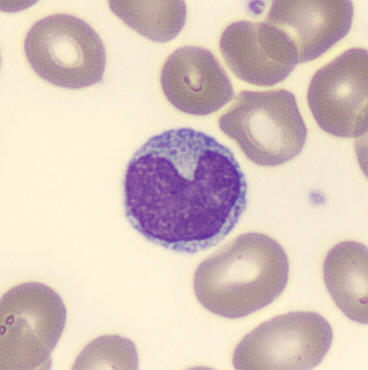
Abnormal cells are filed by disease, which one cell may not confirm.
Blood smear, cell morphology.
Cell type: large granular lymphocyte.